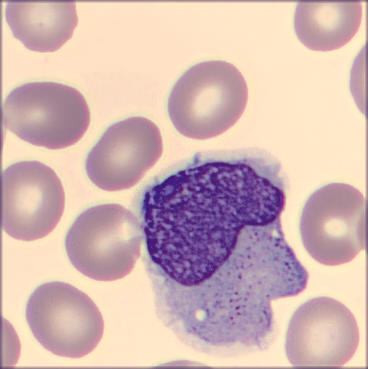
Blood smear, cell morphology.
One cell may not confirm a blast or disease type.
Monocyte.